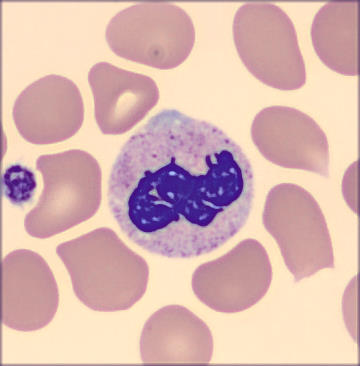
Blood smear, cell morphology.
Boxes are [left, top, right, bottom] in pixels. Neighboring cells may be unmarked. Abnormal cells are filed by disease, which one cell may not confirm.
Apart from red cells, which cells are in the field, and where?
Neutrophil: [106, 108, 256, 261]